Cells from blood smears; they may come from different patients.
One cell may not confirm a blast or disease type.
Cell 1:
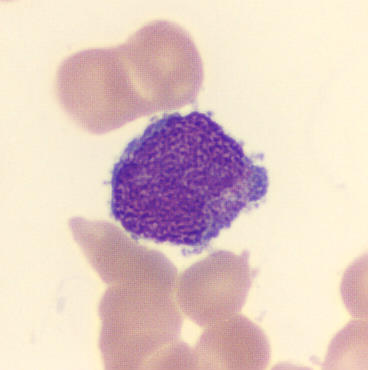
Acute promyelocytic leukemia (AML-M3) cell.
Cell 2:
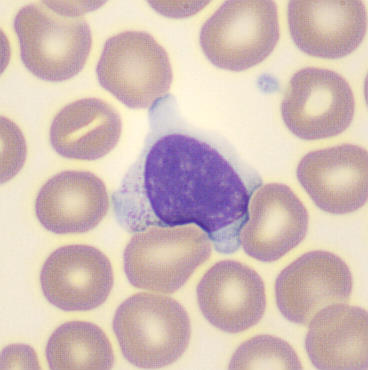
Chronic lymphocytic leukemia cell.
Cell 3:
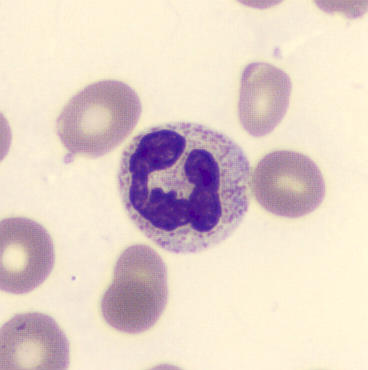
Neutrophil.